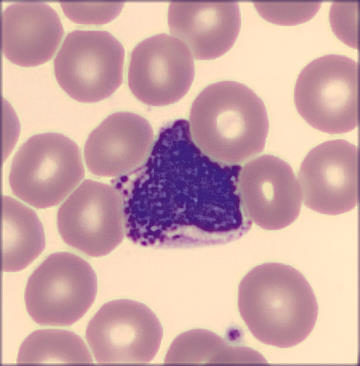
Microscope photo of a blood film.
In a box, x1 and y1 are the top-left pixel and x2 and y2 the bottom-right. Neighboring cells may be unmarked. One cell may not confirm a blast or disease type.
Basophil: x1=117 y1=119 x2=254 y2=252